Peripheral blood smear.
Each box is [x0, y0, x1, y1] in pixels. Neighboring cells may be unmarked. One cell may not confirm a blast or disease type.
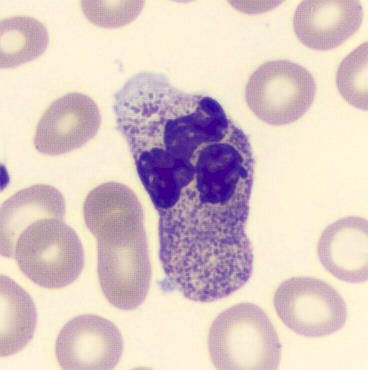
[115, 70, 262, 309]: neutrophil